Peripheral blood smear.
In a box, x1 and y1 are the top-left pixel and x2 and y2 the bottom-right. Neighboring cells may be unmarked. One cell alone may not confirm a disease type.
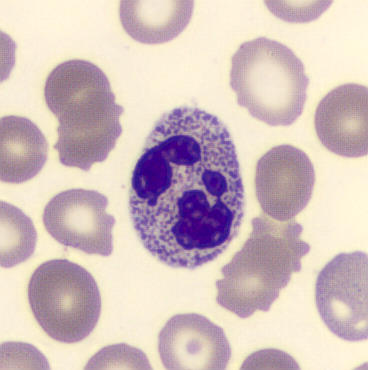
Neutrophil: x1=126 y1=104 x2=250 y2=271